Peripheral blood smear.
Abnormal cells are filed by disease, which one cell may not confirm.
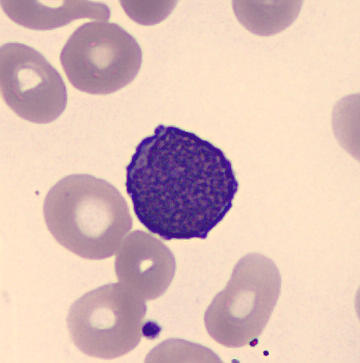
Acute promyelocytic leukemia (AML-M3) cell.